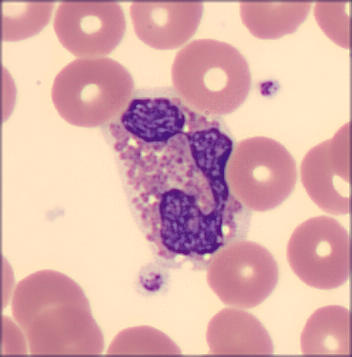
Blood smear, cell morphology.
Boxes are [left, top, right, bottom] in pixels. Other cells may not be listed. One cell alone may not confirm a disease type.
Eosinophil: [103, 92, 246, 271]